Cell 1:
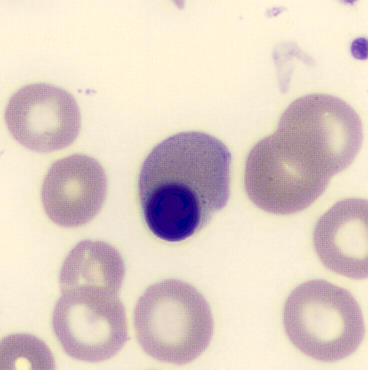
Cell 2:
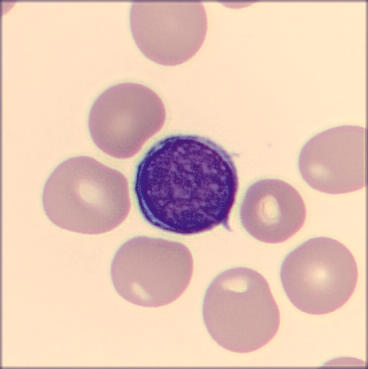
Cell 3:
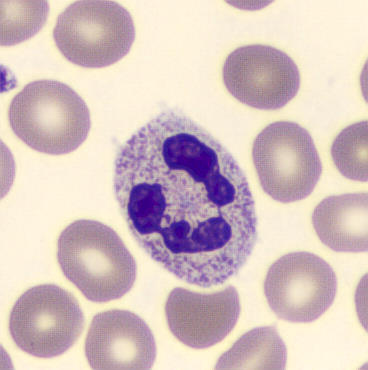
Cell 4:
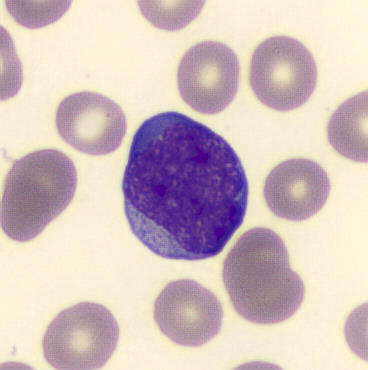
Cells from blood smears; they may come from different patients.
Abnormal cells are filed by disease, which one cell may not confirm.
Cell 1: erythroblast
Cell 2: lymphocyte
Cell 3: neutrophil
Cell 4: undifferentiated blast